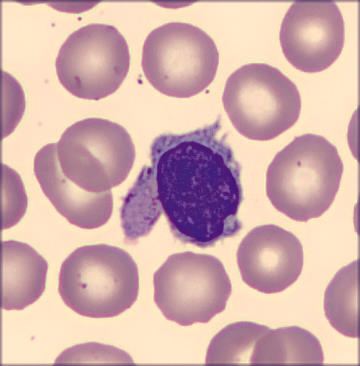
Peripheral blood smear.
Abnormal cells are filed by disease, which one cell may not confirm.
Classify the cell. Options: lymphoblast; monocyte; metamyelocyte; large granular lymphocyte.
The cell is a large granular lymphocyte.